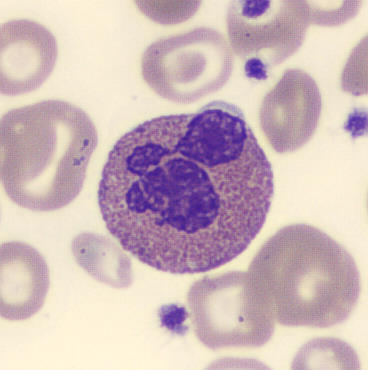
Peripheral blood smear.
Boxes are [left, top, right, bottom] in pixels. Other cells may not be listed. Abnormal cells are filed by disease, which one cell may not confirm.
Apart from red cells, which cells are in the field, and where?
Eosinophil: [95, 101, 277, 277]